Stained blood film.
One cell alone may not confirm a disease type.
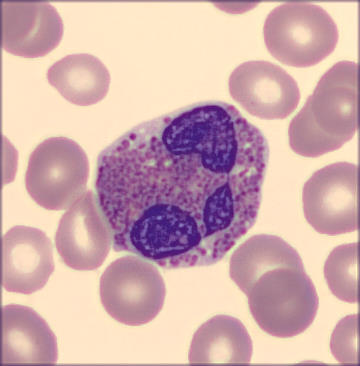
This is an eosinophil.